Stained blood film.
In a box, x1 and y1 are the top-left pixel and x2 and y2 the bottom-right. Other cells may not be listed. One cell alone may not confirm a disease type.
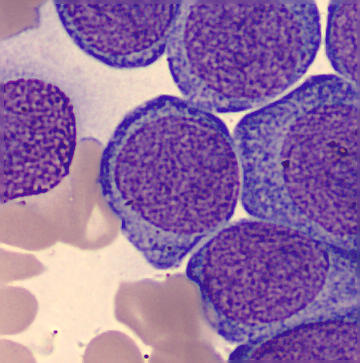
Monoblast: x1=94 y1=96 x2=241 y2=270